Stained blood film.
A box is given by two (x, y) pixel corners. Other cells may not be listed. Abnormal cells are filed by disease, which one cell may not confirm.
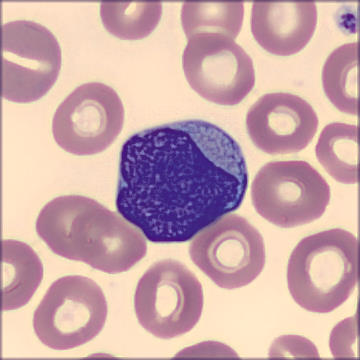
Myeloblast: (113, 116)-(249, 244)